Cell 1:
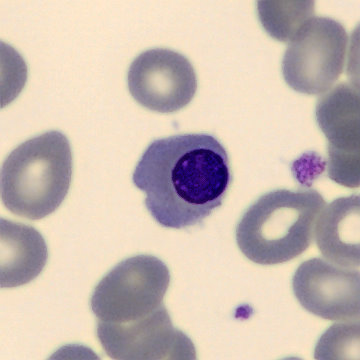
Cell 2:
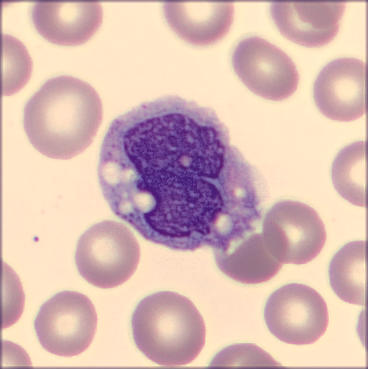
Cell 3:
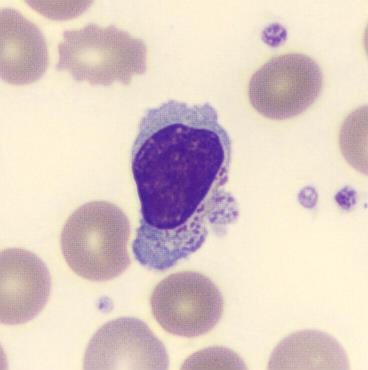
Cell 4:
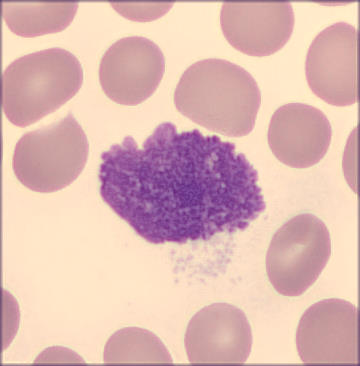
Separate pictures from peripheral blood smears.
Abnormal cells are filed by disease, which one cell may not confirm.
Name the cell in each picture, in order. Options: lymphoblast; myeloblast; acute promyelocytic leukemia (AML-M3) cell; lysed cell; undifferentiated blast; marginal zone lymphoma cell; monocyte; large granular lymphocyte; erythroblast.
Cell 1: erythroblast
Cell 2: monocyte
Cell 3: large granular lymphocyte
Cell 4: lysed cell